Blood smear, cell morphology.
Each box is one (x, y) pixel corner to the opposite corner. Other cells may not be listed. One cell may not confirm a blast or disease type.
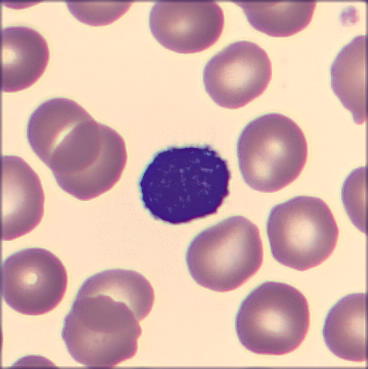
Lymphocyte: (136, 141) to (231, 224)